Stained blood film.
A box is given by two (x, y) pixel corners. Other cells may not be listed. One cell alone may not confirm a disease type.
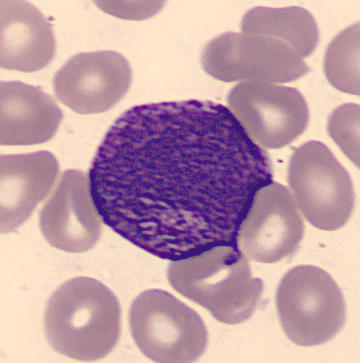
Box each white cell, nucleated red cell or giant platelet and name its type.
Promyelocyte: (88, 99)-(270, 262)